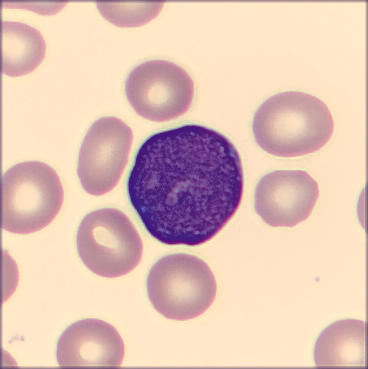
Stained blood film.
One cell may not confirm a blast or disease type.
Lymphoblast.